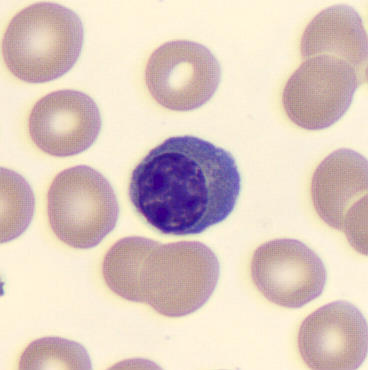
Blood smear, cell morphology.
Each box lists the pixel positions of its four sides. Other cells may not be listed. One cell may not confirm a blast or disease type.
Erythroblast: left=127, top=132, right=243, bottom=239